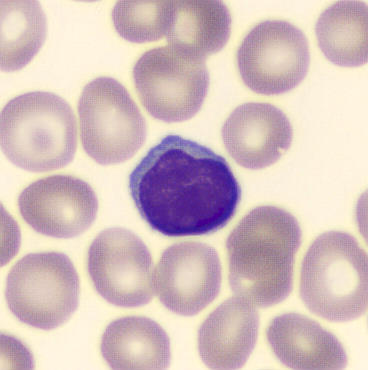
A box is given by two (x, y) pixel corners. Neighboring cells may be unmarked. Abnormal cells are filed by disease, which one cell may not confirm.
Microscope photo of a blood film.
Marginal zone lymphoma cell: (127, 132)-(242, 238)